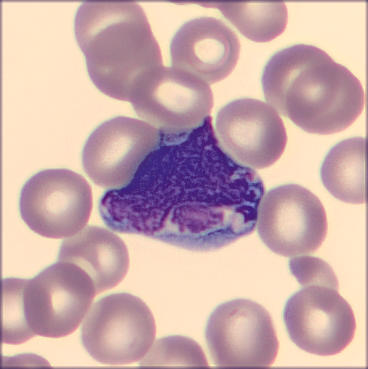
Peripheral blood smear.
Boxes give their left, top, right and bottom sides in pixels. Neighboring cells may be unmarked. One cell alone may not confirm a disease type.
left=97, top=117, right=266, bottom=255: undifferentiated blast